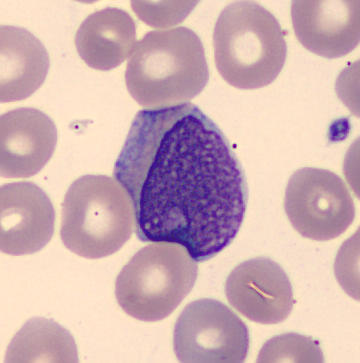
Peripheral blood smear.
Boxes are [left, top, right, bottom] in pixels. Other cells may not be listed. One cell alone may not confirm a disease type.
Myeloblast: [112, 102, 250, 262]